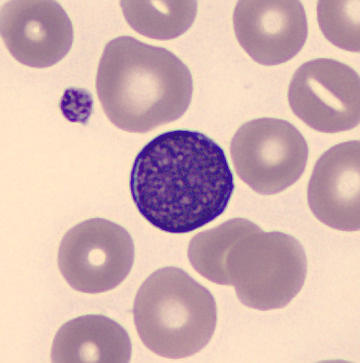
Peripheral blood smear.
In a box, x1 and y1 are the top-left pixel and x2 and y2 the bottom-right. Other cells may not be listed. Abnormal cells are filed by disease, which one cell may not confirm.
Chronic lymphocytic leukemia cell: x1=127 y1=127 x2=235 y2=235